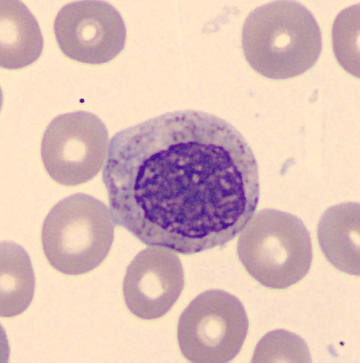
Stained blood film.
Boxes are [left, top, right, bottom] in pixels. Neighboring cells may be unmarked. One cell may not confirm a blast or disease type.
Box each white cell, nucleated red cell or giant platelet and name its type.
Myelocyte: [103, 107, 260, 254]